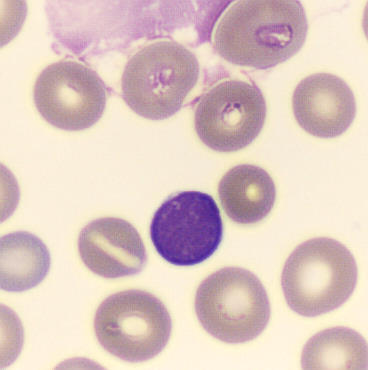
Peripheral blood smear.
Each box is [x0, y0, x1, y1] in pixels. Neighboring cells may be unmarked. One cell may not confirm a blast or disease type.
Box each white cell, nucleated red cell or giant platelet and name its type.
Follicular lymphoma cell: [148, 188, 225, 267]